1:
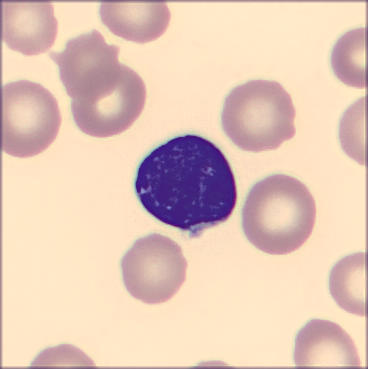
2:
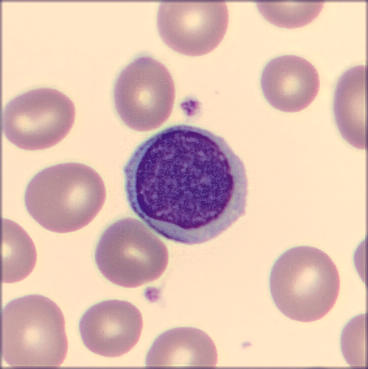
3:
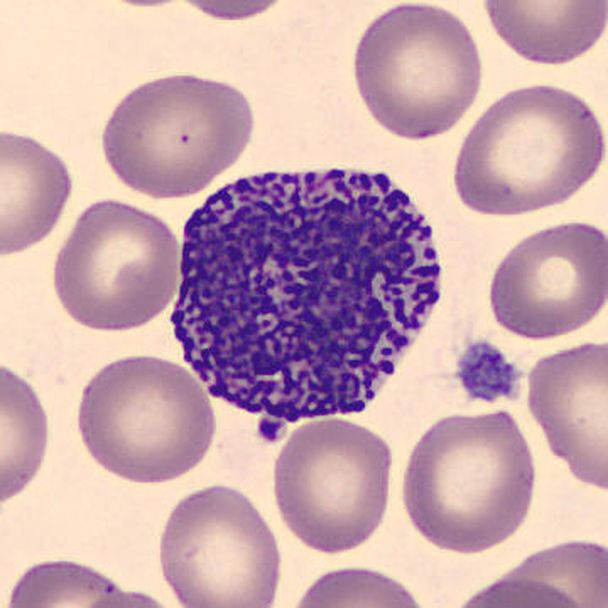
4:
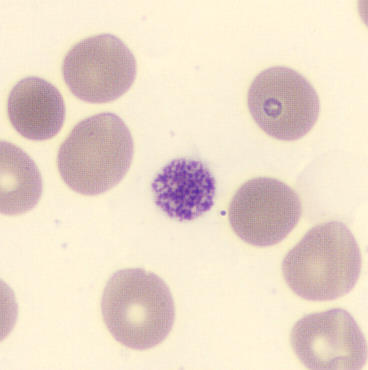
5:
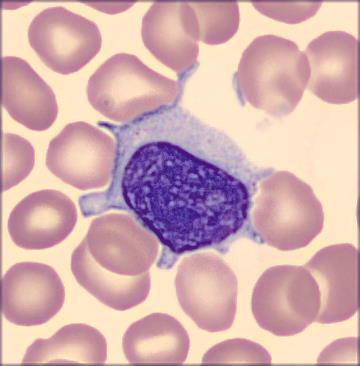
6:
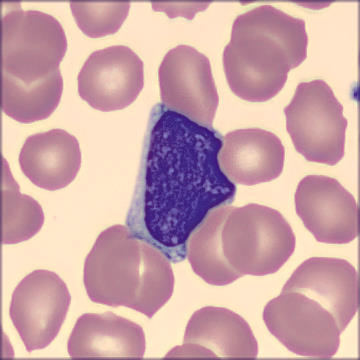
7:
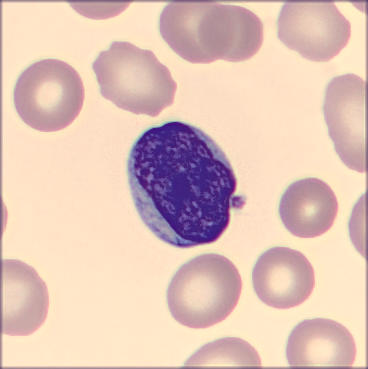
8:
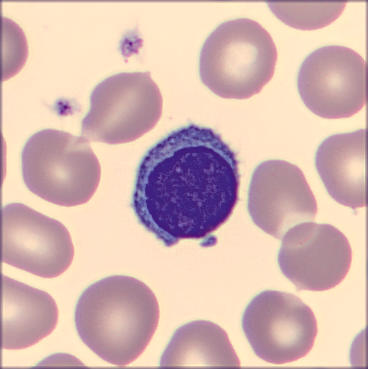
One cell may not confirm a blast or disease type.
Stained blood films; one typed cell per picture, not always from one patient.
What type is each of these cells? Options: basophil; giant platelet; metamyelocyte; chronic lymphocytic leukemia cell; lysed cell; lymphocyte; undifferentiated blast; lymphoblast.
1: lymphoblast
2: lymphocyte
3: basophil
4: giant platelet
5: chronic lymphocytic leukemia cell
6: chronic lymphocytic leukemia cell
7: chronic lymphocytic leukemia cell
8: lymphocyte